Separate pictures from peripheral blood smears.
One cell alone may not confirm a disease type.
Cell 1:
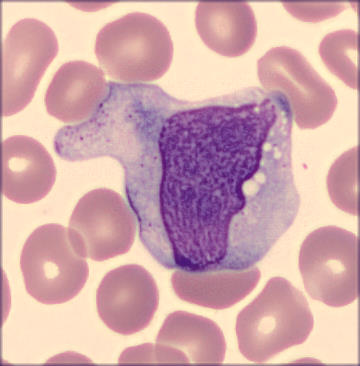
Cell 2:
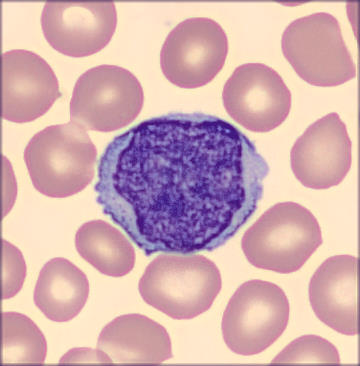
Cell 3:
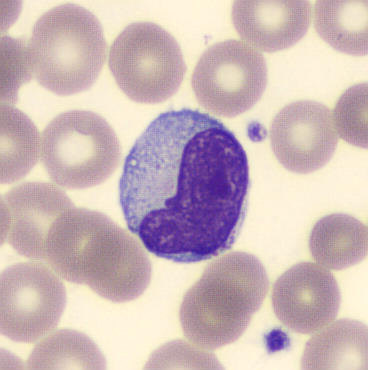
Cell 1: monocyte
Cell 2: chronic lymphocytic leukemia cell
Cell 3: hyperbasophilic/activated lymphocyte